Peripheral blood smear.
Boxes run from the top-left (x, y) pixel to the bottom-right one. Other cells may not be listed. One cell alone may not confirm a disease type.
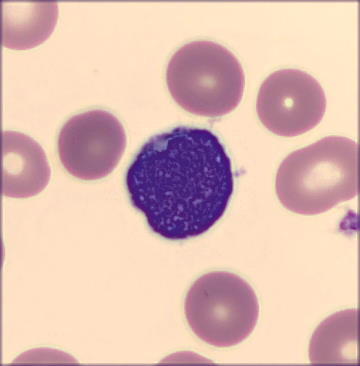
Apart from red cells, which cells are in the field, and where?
Lymphoblast: (125, 122) to (235, 241)